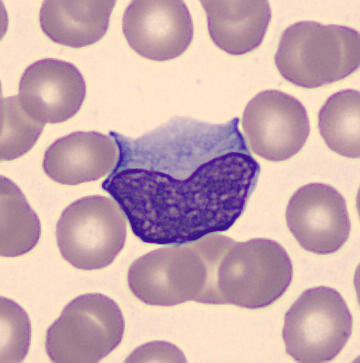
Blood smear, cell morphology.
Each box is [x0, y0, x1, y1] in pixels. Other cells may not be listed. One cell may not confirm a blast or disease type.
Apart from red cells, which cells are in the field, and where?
Hyperbasophilic/activated lymphocyte: [103, 114, 261, 246]